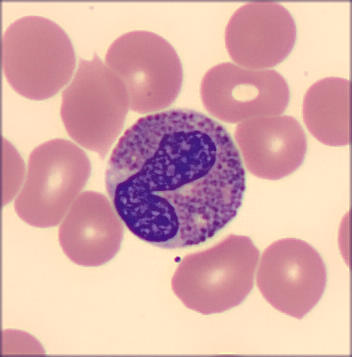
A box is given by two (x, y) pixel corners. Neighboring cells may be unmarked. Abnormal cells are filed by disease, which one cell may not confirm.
Peripheral blood smear.
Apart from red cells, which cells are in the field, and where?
Eosinophil: (103, 107)-(246, 252)